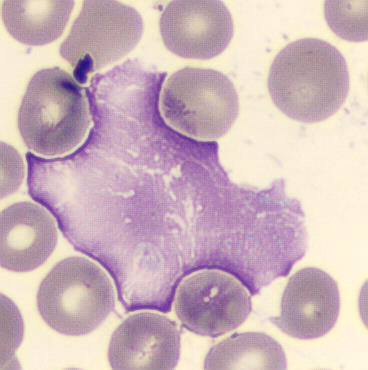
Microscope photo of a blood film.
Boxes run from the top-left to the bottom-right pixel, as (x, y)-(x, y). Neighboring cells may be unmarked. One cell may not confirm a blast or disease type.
Lysed cell: (40, 55)-(318, 251)